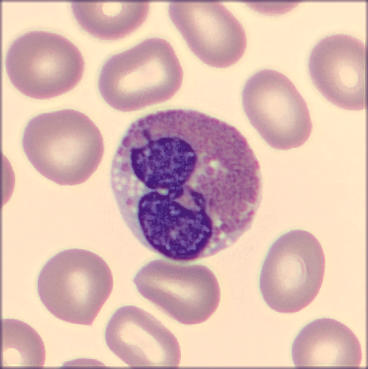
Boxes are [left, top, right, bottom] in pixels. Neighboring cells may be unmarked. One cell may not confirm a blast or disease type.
Blood smear, cell morphology.
[108, 108, 262, 263]: eosinophil